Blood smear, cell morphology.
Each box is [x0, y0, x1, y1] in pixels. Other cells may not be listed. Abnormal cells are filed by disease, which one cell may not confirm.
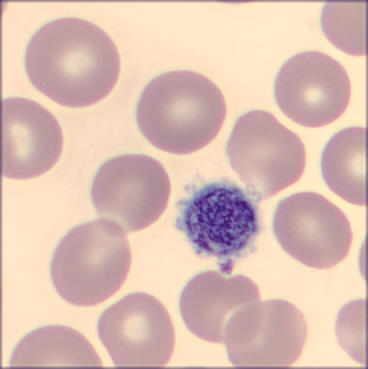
[174, 177, 262, 267]: giant platelet